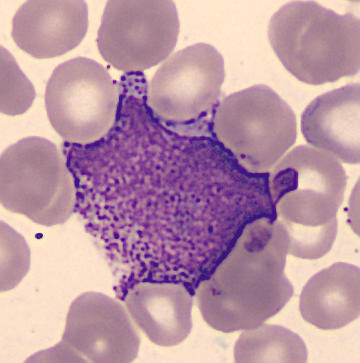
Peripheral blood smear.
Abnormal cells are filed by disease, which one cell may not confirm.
Cell type: promyelocyte.